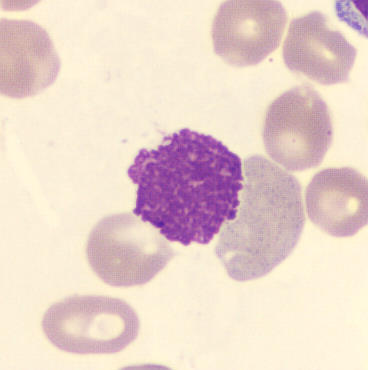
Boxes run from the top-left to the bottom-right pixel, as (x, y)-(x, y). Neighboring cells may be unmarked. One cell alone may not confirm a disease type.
Blood smear, cell morphology.
Lysed cell: (128, 125)-(244, 248)